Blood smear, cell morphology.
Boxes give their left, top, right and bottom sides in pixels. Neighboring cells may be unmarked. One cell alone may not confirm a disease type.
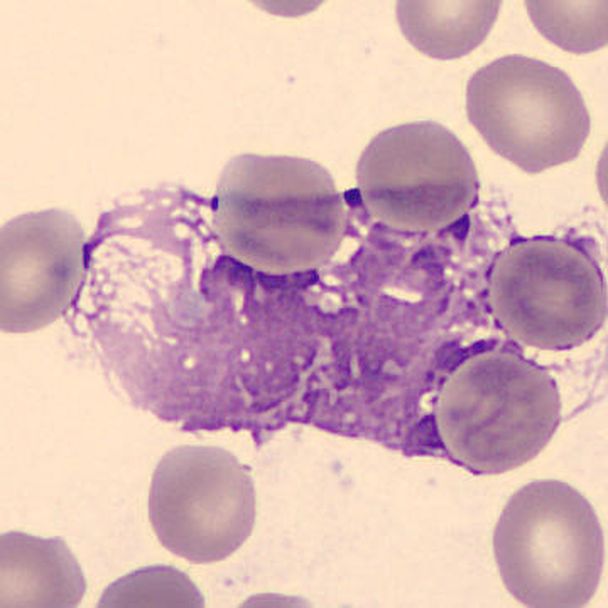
left=82, top=158, right=607, bottom=479: lysed cell